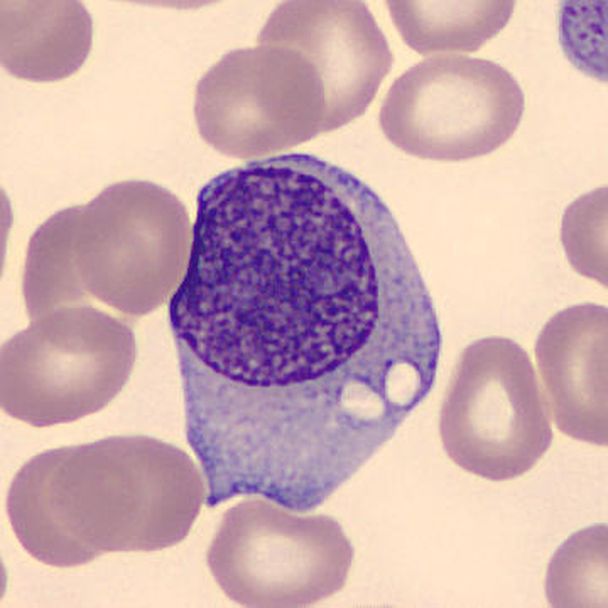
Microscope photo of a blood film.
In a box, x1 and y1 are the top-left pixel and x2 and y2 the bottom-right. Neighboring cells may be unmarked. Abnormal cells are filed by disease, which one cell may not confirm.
Myeloblast: x1=164 y1=143 x2=445 y2=515